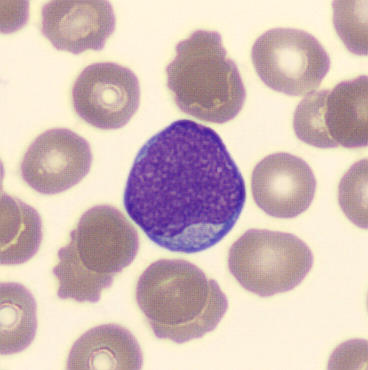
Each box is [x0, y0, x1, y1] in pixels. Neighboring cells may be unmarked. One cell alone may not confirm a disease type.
Peripheral blood smear.
Undifferentiated blast: [121, 116, 250, 257]